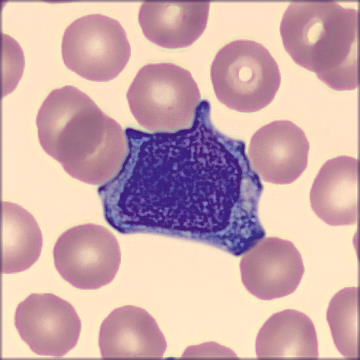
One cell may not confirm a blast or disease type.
Microscope photo of a blood film.
This is a lymphoblast.